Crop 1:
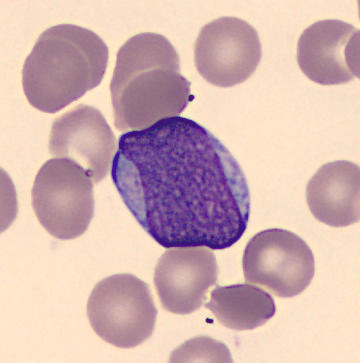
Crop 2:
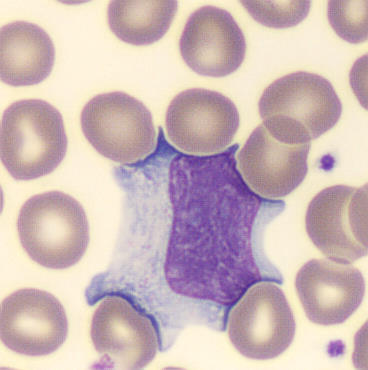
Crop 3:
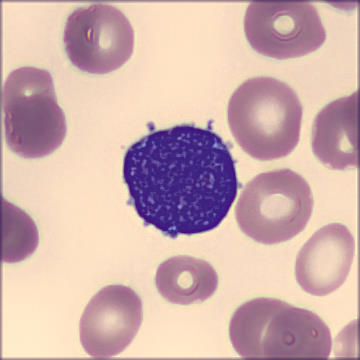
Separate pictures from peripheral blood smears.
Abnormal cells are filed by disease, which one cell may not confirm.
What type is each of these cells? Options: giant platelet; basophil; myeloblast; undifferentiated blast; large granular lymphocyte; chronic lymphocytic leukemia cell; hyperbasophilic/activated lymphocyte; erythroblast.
Crop 1: myeloblast
Crop 2: hyperbasophilic/activated lymphocyte
Crop 3: undifferentiated blast